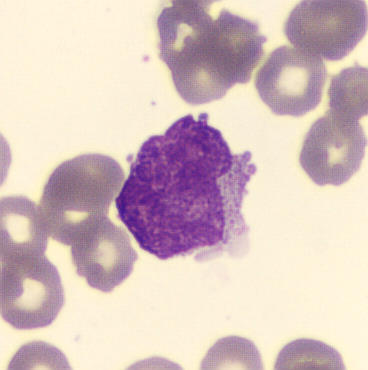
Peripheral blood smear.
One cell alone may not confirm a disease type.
Acute promyelocytic leukemia (AML-M3) cell.